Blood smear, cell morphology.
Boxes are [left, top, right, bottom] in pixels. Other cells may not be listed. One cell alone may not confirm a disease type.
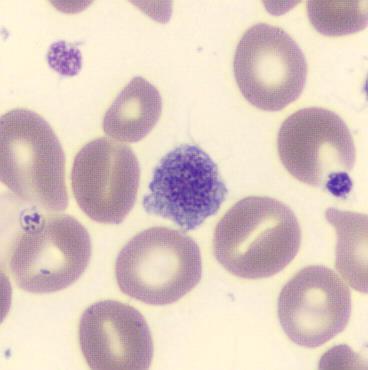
Giant platelet: [143, 141, 227, 231]